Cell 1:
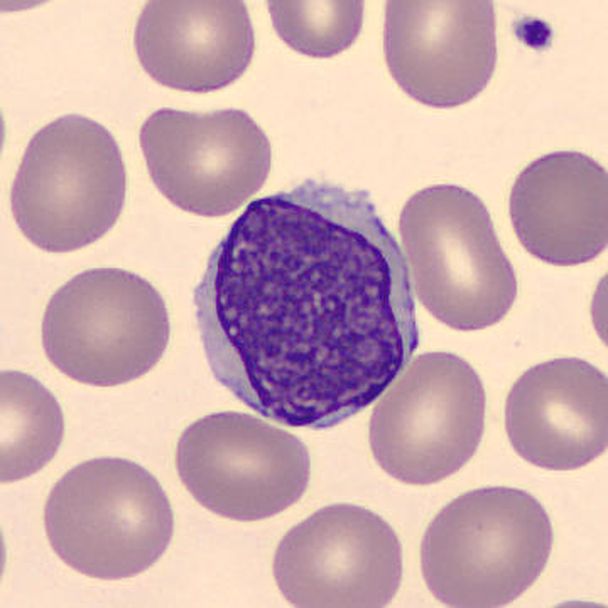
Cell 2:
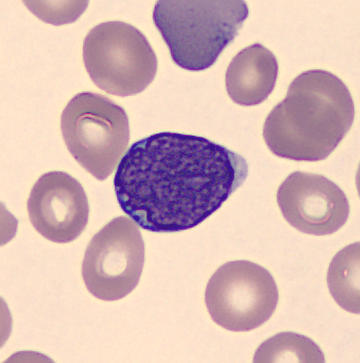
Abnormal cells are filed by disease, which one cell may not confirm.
Stained blood films; one typed cell per picture, not always from one patient.
Cell 1: marginal zone lymphoma cell
Cell 2: lymphoblast